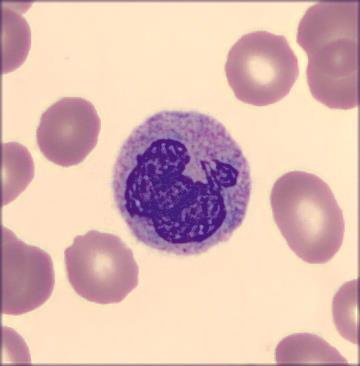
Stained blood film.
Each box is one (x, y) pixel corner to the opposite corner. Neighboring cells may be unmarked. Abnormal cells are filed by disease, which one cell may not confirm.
Monocyte: (110, 107) to (252, 257)